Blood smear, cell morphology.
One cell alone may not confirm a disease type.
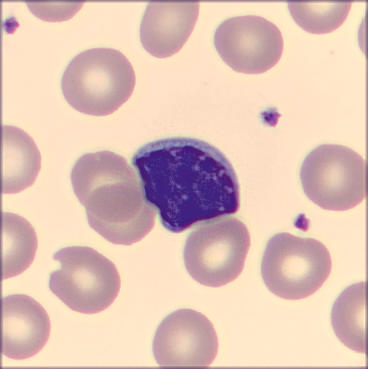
Chronic lymphocytic leukemia cell.